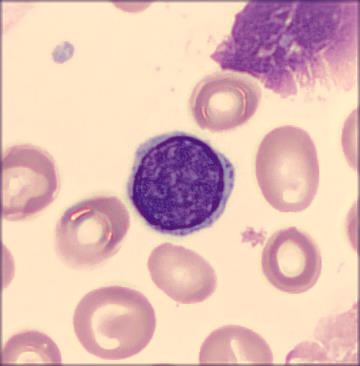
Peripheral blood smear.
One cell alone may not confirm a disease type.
This is a chronic lymphocytic leukemia cell.